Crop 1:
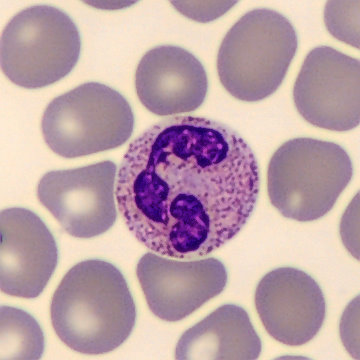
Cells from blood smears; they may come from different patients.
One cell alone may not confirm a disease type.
Neutrophil.
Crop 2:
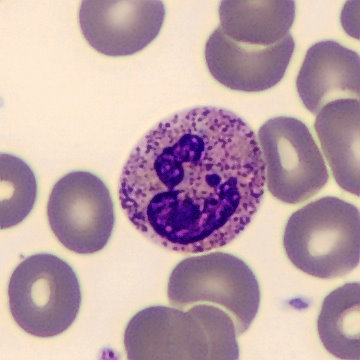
Neutrophil.